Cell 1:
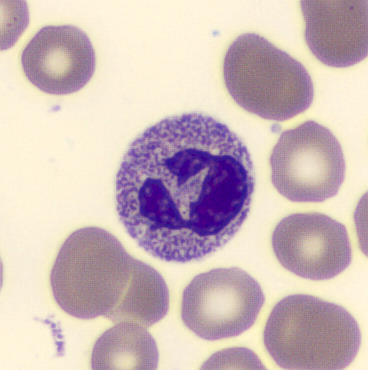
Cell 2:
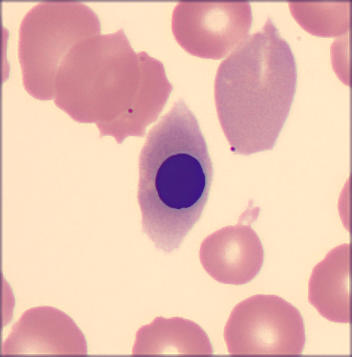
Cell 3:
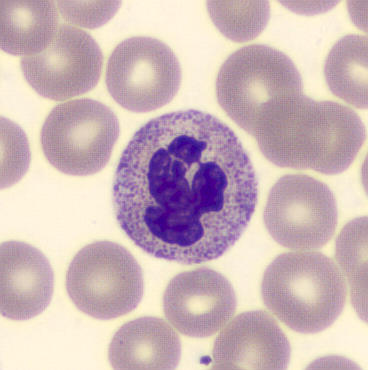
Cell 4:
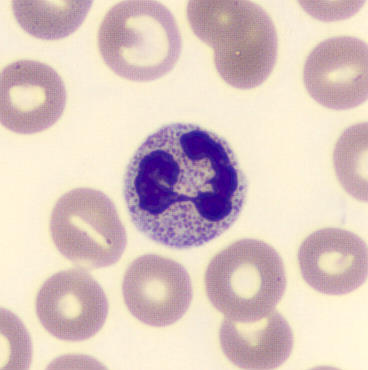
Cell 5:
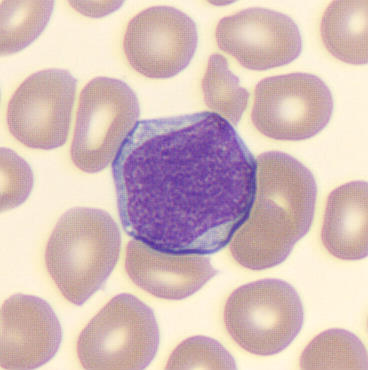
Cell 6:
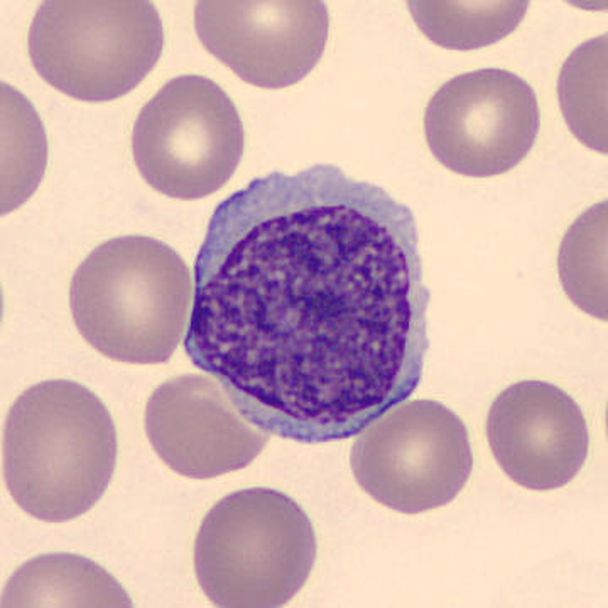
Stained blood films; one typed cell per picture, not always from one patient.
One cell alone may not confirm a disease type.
Cell 1: neutrophil
Cell 2: erythroblast
Cell 3: neutrophil
Cell 4: neutrophil
Cell 5: mantle cell lymphoma cell
Cell 6: marginal zone lymphoma cell